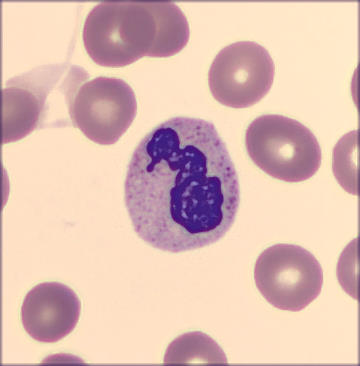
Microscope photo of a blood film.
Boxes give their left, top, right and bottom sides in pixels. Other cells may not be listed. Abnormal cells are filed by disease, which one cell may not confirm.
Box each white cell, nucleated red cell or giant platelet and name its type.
Neutrophil: left=123, top=115, right=241, bottom=255